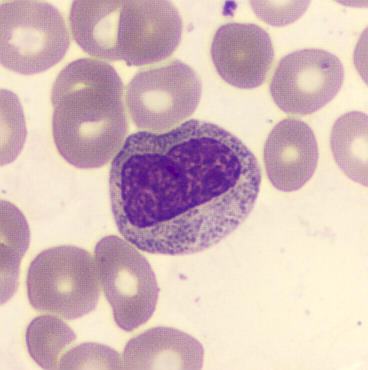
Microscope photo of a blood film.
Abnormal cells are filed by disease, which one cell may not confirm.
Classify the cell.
Metamyelocyte.